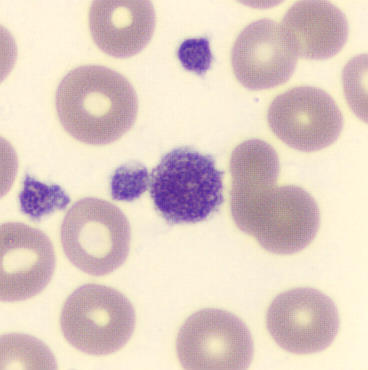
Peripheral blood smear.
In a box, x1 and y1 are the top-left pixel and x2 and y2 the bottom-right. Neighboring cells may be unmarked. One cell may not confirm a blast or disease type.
x1=150 y1=144 x2=224 y2=224: giant platelet